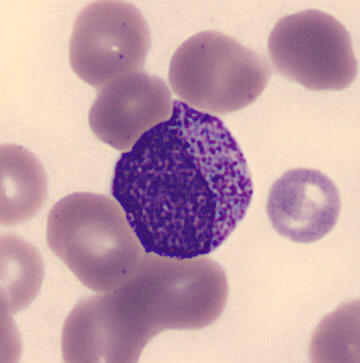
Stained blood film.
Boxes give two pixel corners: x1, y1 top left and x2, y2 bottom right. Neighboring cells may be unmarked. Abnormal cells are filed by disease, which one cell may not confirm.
Myelocyte: x1=75 y1=100 x2=269 y2=273